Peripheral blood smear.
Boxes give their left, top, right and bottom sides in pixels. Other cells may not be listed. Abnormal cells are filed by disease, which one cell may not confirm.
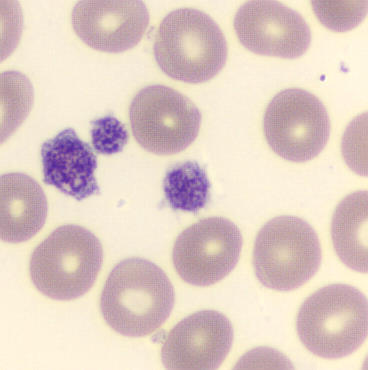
Giant platelet: left=14, top=111, right=91, bottom=212
Giant platelet: left=157, top=145, right=218, bottom=219